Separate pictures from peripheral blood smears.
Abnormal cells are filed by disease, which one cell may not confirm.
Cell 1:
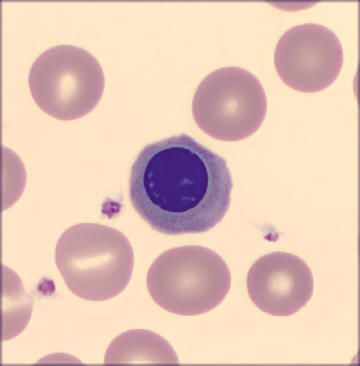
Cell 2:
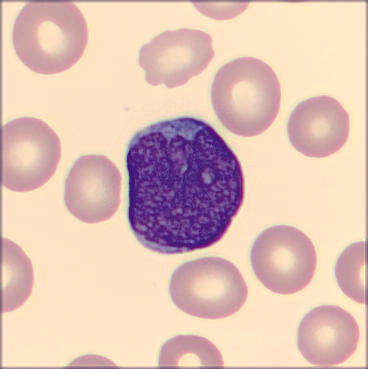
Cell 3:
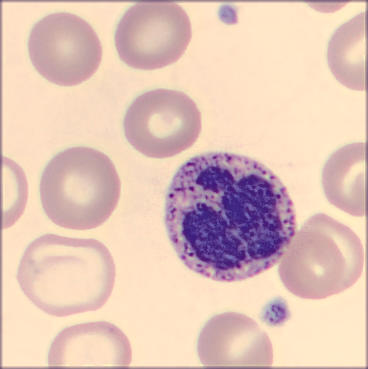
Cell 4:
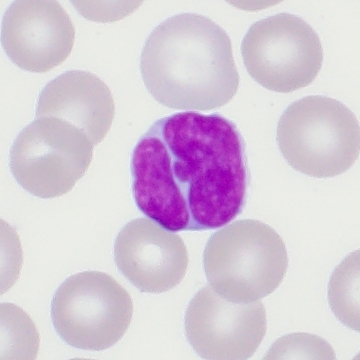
Cell 1: erythroblast
Cell 2: lymphoblast
Cell 3: basophil
Cell 4: follicular lymphoma cell